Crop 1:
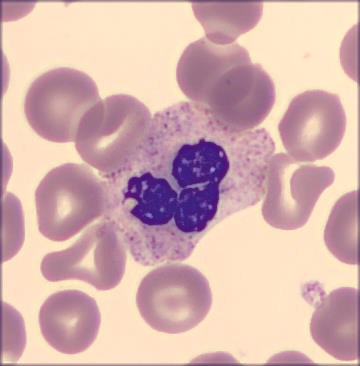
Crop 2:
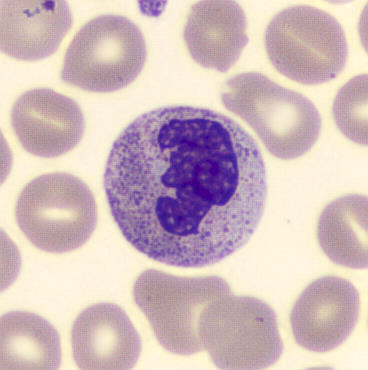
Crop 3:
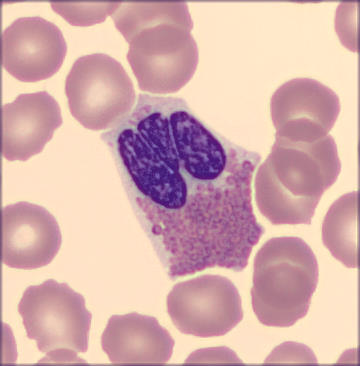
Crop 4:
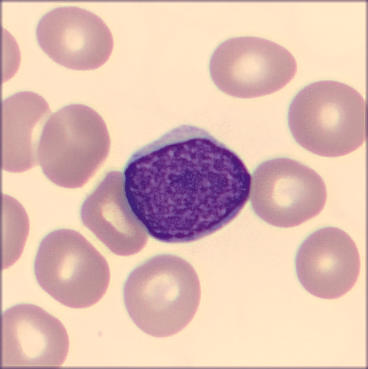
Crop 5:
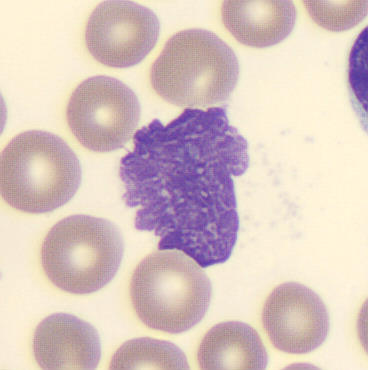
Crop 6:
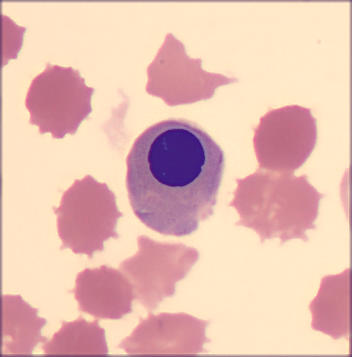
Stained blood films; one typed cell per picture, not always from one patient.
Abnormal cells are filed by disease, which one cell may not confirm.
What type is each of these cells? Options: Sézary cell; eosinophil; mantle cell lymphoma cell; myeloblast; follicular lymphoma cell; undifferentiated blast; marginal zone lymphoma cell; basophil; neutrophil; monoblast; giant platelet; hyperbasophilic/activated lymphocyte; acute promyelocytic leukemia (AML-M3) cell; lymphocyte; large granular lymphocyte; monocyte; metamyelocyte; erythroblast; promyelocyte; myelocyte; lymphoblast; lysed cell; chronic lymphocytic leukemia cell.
Crop 1: neutrophil
Crop 2: neutrophil
Crop 3: eosinophil
Crop 4: lymphoblast
Crop 5: lysed cell
Crop 6: erythroblast